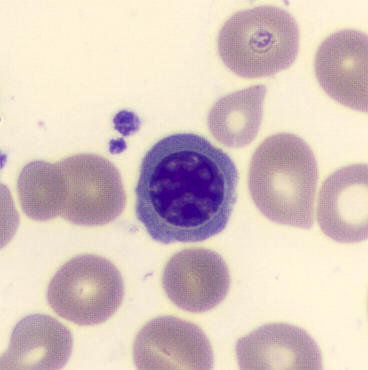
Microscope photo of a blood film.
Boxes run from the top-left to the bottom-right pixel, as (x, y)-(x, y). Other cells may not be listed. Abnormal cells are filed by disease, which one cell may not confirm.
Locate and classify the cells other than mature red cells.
Erythroblast: (133, 129)-(241, 247)